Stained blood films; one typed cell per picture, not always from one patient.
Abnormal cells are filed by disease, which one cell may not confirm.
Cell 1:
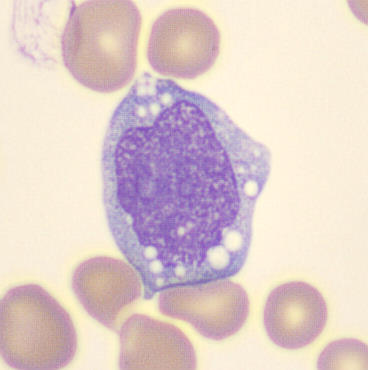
Monocyte.
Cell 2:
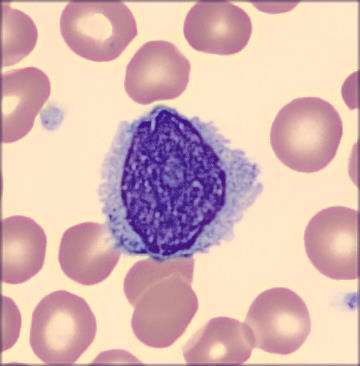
Marginal zone lymphoma cell.
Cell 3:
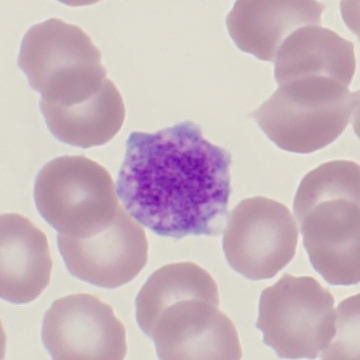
Giant platelet.
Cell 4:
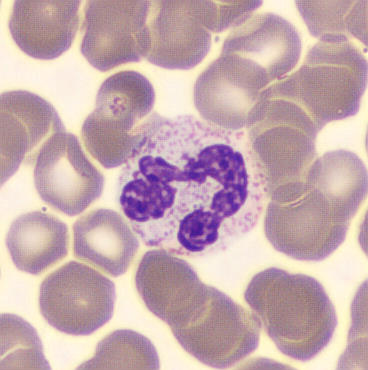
Neutrophil.